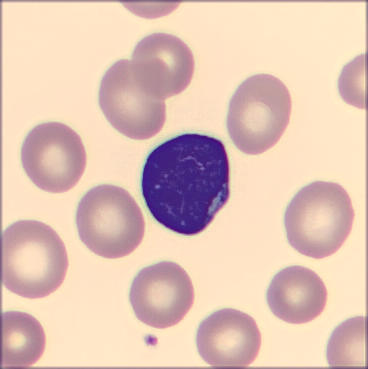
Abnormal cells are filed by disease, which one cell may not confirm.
Microscope photo of a blood film.
This is a lymphoblast.